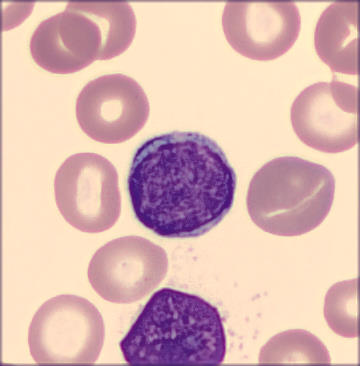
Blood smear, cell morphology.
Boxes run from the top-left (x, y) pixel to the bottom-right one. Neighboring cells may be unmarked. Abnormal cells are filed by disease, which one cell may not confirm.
Lysed cell: (116, 259) to (258, 366)
Chronic lymphocytic leukemia cell: (125, 128) to (237, 239)